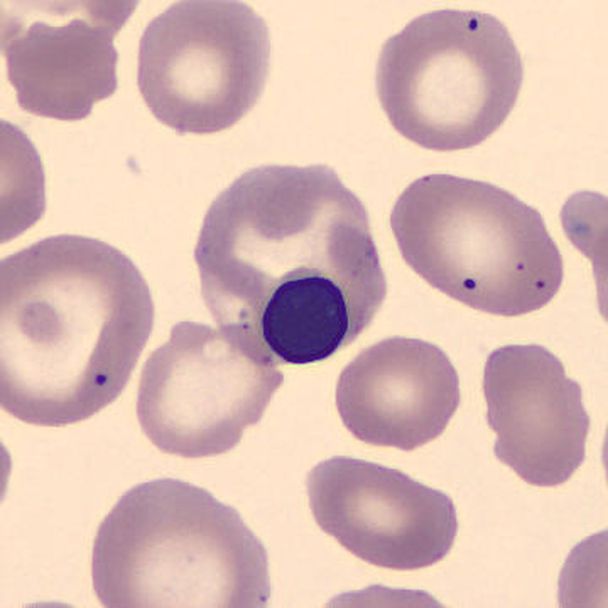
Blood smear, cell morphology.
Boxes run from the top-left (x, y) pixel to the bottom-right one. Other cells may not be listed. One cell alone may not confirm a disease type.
(191, 161) to (386, 366): erythroblast